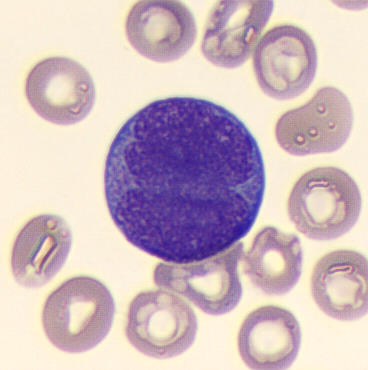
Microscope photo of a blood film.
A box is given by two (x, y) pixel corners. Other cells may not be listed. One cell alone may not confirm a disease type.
Acute promyelocytic leukemia (AML-M3) cell: (97, 90)-(268, 271)